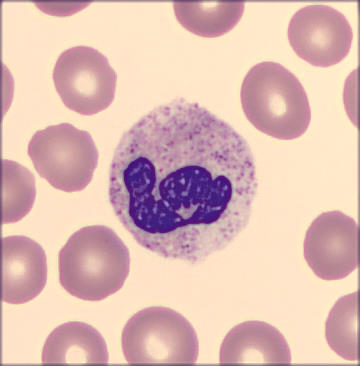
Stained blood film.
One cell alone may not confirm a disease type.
Neutrophil.